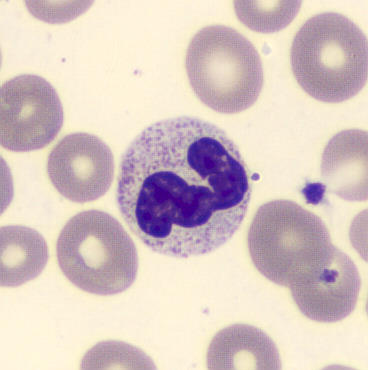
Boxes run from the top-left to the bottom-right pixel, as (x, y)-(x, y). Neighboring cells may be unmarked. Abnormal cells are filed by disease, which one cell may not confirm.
Peripheral blood smear.
Neutrophil: (113, 115)-(253, 261)